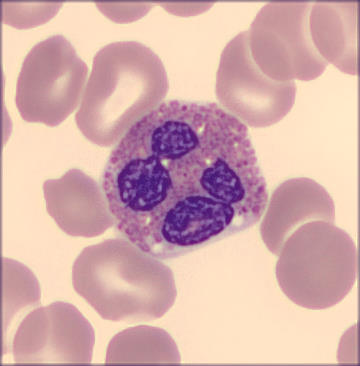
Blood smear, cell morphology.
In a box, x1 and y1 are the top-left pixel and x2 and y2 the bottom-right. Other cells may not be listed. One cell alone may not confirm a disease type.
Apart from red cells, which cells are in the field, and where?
Eosinophil: x1=101 y1=98 x2=266 y2=260